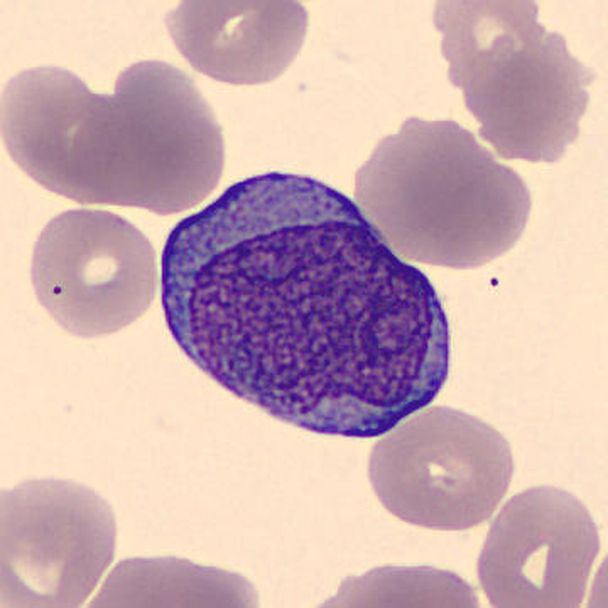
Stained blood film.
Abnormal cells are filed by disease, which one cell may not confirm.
Classified as a myeloblast.